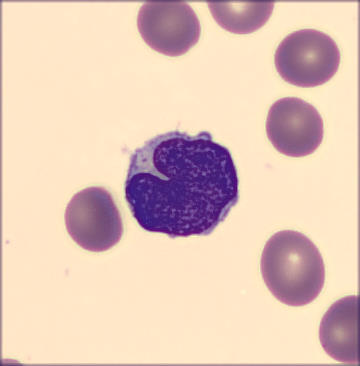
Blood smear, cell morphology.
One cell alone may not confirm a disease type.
Classified as a follicular lymphoma cell.